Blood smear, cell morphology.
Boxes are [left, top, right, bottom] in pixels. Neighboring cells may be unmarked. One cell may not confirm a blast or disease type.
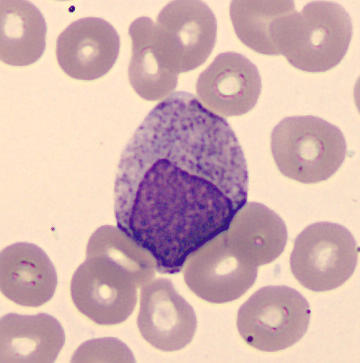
[110, 92, 250, 275]: myelocyte